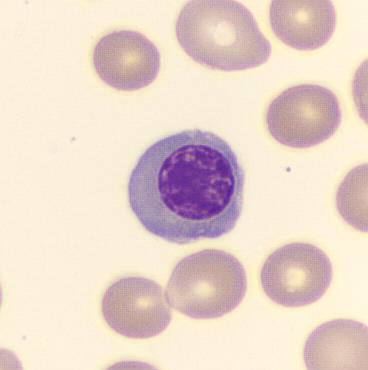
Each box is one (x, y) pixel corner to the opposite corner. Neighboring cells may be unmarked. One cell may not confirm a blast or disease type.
Microscope photo of a blood film.
(127, 125) to (247, 246): erythroblast